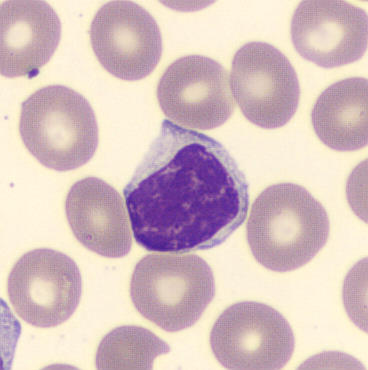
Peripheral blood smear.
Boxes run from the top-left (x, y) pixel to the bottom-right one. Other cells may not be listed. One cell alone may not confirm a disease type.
Chronic lymphocytic leukemia cell: (122, 120) to (251, 257)